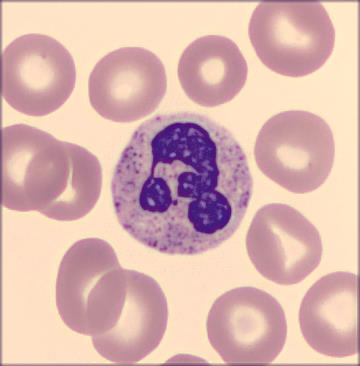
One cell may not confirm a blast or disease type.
Stained blood film.
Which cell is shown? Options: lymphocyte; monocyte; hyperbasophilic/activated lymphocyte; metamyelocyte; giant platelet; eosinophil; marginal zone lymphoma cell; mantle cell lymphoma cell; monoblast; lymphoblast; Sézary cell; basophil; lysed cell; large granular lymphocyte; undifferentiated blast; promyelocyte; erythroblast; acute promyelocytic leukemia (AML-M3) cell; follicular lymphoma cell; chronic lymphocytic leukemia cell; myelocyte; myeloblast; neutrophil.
The cell is a neutrophil.